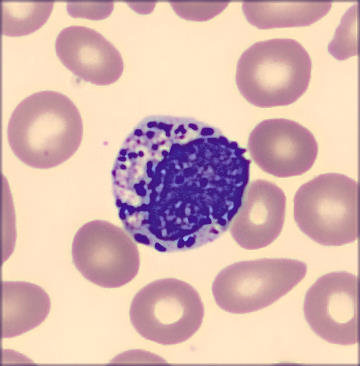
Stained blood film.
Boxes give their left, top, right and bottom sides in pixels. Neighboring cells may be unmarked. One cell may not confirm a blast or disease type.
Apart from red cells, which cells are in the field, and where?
Basophil: left=108, top=114, right=250, bottom=255